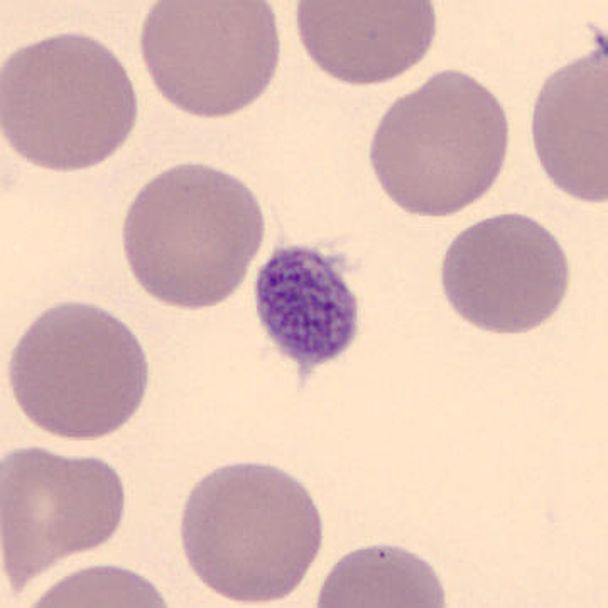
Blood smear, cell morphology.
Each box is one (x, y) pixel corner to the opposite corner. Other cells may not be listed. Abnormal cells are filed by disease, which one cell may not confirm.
Giant platelet: (255, 245) to (361, 367)